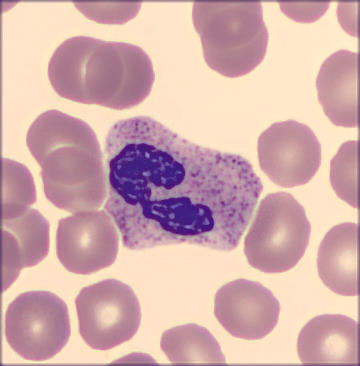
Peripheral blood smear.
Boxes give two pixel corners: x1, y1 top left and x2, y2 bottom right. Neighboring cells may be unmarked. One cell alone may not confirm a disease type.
Neutrophil: x1=102 y1=116 x2=261 y2=254